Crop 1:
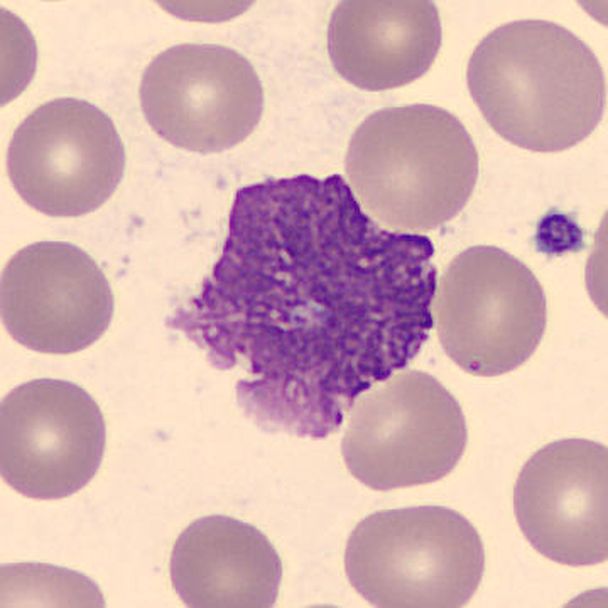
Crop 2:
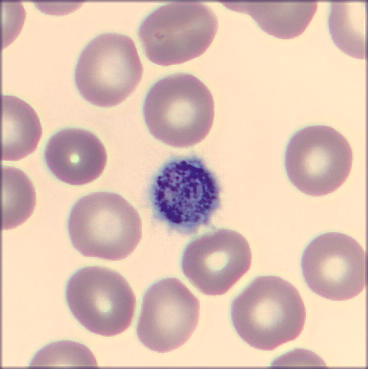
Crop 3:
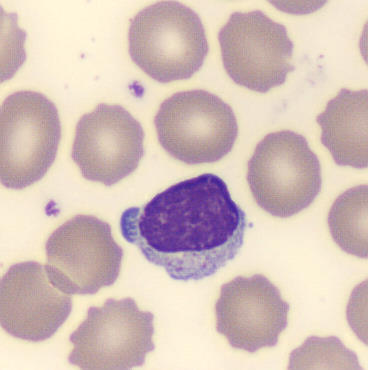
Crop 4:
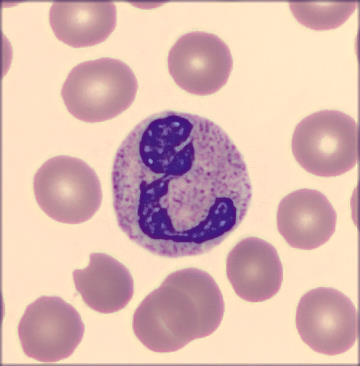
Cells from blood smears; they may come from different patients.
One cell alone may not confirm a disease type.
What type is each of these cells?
Crop 1: lysed cell
Crop 2: giant platelet
Crop 3: large granular lymphocyte
Crop 4: neutrophil